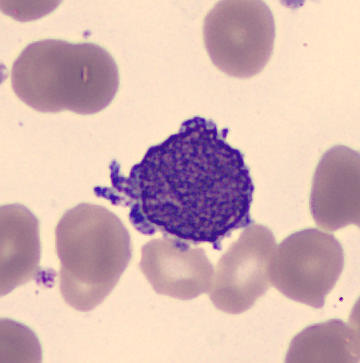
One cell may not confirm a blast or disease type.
Blood smear, cell morphology.
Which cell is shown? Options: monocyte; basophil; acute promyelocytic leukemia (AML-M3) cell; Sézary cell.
This is an acute promyelocytic leukemia (AML-M3) cell.